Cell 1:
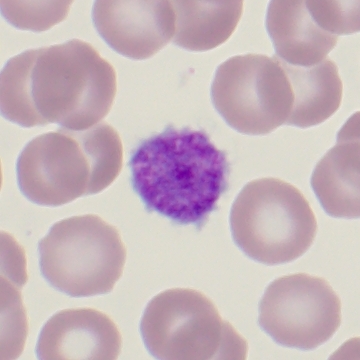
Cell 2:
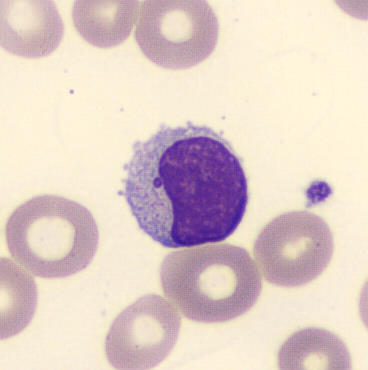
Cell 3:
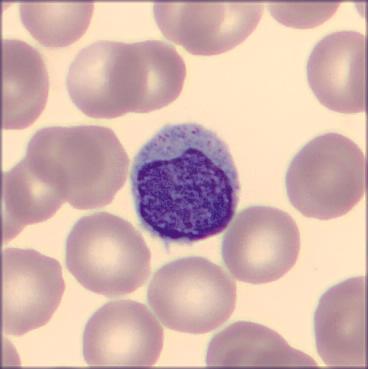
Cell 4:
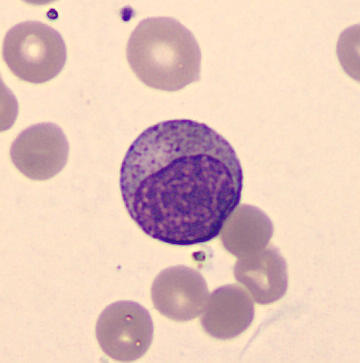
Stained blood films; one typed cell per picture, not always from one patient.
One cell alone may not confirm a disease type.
Cell 1: giant platelet
Cell 2: lymphocyte
Cell 3: large granular lymphocyte
Cell 4: myelocyte